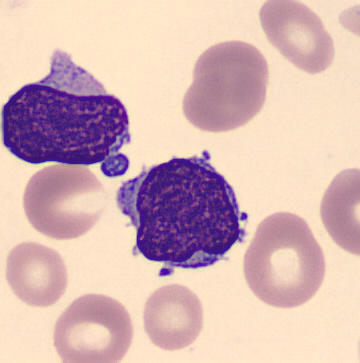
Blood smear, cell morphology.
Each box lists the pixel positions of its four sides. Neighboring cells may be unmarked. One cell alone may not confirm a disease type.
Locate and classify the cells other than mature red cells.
Lymphocyte: left=3, top=50, right=131, bottom=168
Lymphocyte: left=118, top=152, right=244, bottom=271